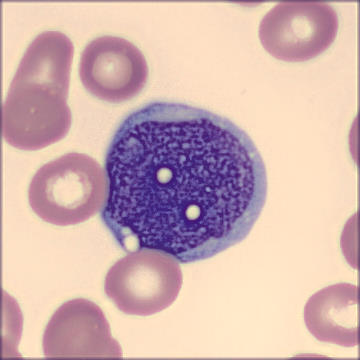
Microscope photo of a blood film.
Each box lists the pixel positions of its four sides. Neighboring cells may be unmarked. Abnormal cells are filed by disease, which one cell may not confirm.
Undifferentiated blast: left=96, top=98, right=269, bottom=265